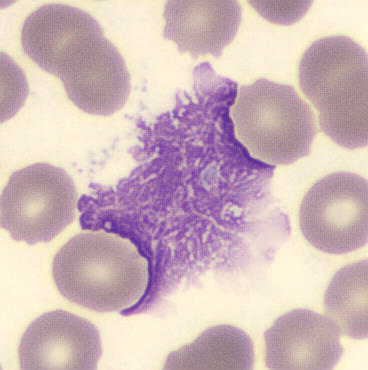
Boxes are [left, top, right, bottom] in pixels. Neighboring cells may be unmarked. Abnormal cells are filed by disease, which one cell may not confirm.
Blood smear, cell morphology.
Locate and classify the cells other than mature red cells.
Lysed cell: [80, 63, 286, 318]